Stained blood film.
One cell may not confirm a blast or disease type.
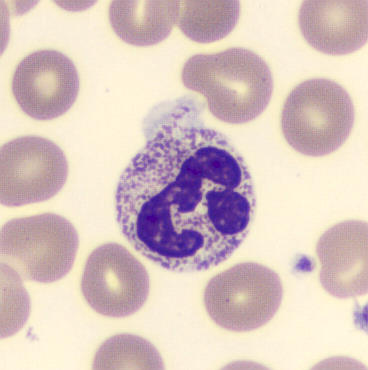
Classified as a neutrophil.